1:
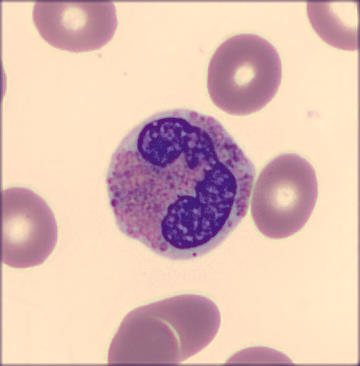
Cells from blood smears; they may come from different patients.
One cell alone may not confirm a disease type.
Eosinophil.
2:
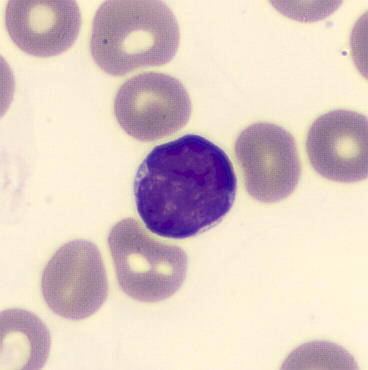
Chronic lymphocytic leukemia cell.